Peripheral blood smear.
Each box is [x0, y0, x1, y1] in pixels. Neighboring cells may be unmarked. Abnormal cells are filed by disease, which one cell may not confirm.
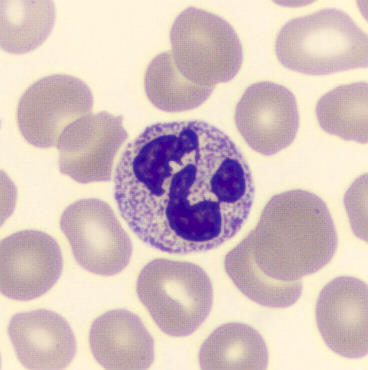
Neutrophil: [112, 117, 257, 257]